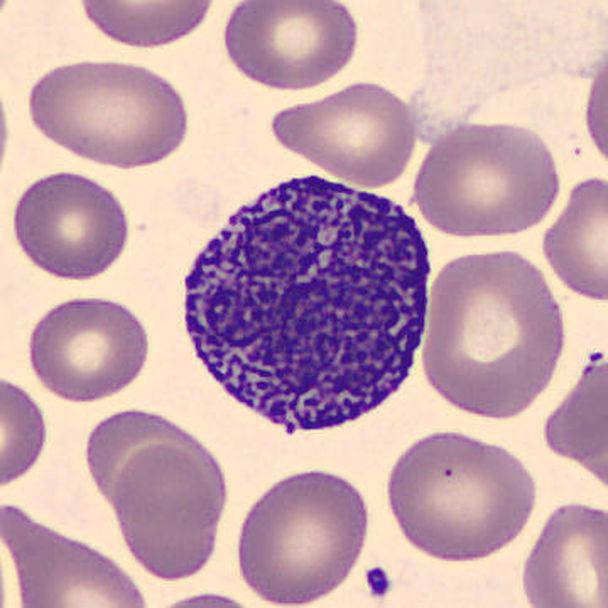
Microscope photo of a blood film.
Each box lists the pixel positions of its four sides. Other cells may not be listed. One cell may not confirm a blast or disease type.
Basophil: left=181, top=171, right=434, bottom=431